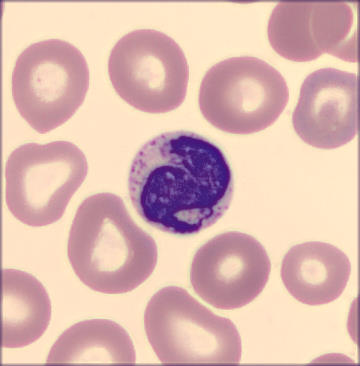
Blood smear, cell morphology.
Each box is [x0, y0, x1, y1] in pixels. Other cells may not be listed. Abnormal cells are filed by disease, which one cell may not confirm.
Neutrophil: [126, 129, 234, 236]